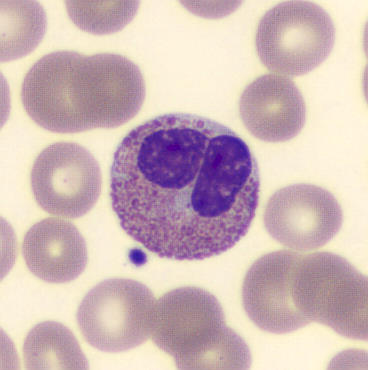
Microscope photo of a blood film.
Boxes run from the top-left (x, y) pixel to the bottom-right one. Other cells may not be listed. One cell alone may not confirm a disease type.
(106, 109) to (263, 262): eosinophil